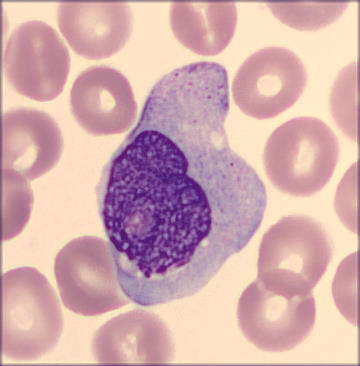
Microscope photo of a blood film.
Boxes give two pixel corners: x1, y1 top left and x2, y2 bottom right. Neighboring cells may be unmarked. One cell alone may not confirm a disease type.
Monocyte: x1=95 y1=60 x2=265 y2=307